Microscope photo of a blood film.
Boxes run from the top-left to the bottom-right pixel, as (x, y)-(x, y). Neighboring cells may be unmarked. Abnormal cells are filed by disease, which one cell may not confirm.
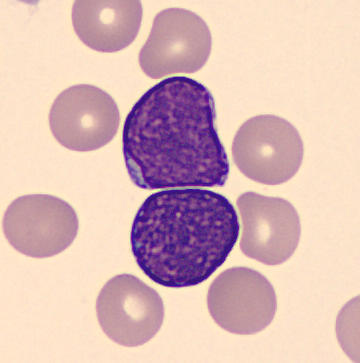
Lymphoblast: (119, 74)-(228, 192)
Lymphoblast: (127, 187)-(239, 289)